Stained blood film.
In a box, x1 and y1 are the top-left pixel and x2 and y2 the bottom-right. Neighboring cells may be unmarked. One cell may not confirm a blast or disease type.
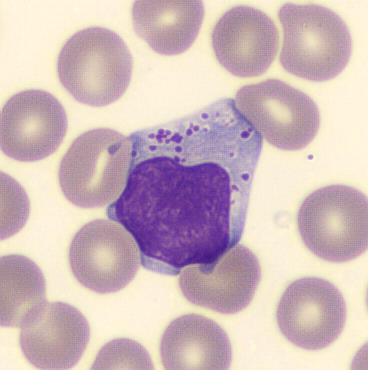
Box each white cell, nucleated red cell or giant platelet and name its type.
Large granular lymphocyte: x1=105 y1=100 x2=263 y2=278